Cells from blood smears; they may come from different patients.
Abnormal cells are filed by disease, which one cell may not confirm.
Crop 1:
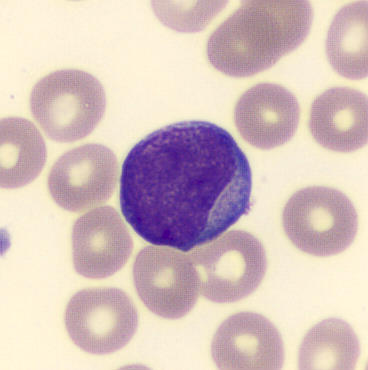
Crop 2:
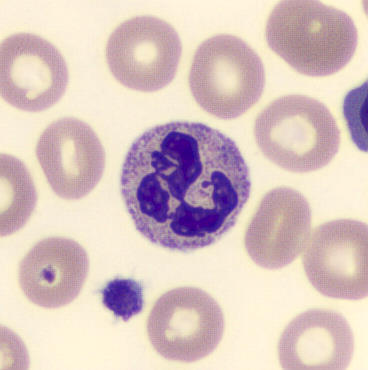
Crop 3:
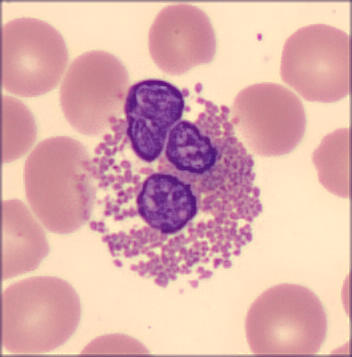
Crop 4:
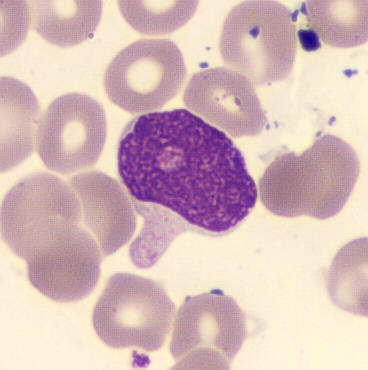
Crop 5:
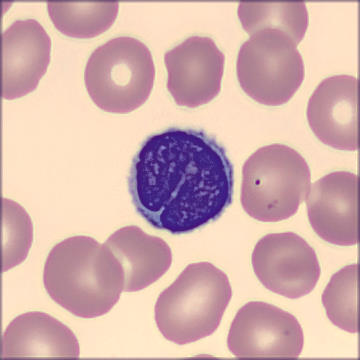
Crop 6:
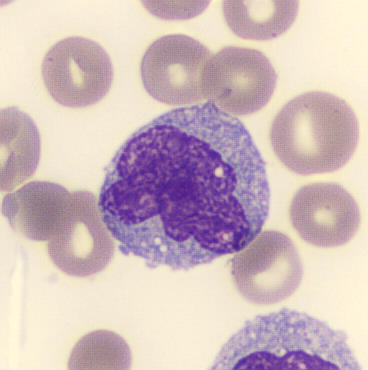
Crop 1: myeloblast
Crop 2: neutrophil
Crop 3: eosinophil
Crop 4: myeloblast
Crop 5: chronic lymphocytic leukemia cell
Crop 6: monocyte